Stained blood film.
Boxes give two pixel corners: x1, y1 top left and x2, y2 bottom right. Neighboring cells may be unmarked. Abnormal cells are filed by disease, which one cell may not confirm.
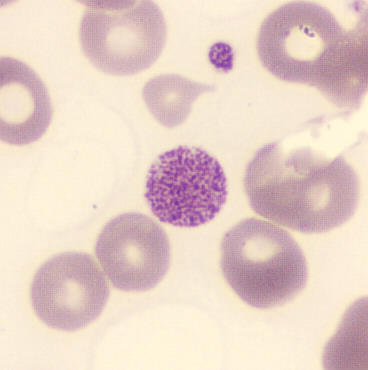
Giant platelet: x1=143 y1=143 x2=230 y2=229